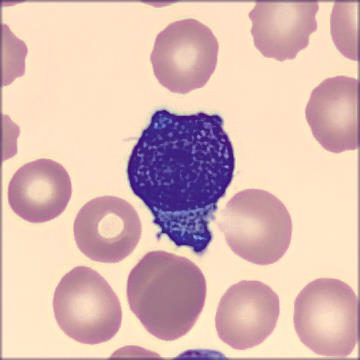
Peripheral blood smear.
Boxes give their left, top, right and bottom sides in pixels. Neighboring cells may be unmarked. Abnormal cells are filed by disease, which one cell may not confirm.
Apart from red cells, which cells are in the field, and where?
Lymphoblast: left=125, top=105, right=237, bottom=252